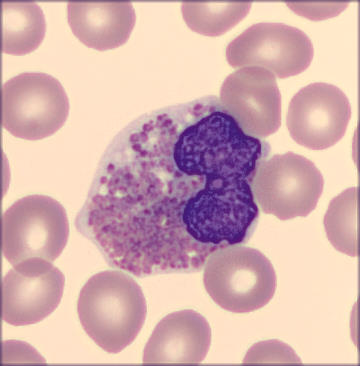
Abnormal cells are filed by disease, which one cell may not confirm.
Peripheral blood smear.
This is an eosinophil.